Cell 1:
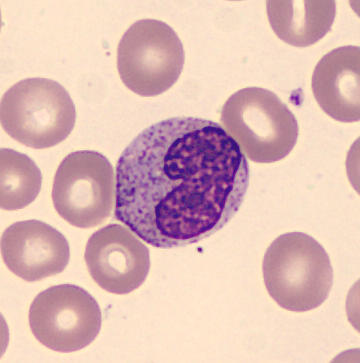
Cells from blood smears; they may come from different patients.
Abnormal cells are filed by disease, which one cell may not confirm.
Metamyelocyte.
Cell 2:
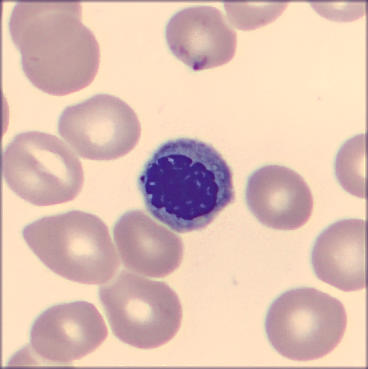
Erythroblast.